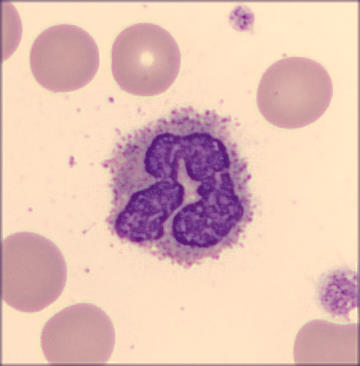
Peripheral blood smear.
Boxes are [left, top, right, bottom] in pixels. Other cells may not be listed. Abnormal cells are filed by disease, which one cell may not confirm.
Lysed cell: [102, 105, 255, 268]